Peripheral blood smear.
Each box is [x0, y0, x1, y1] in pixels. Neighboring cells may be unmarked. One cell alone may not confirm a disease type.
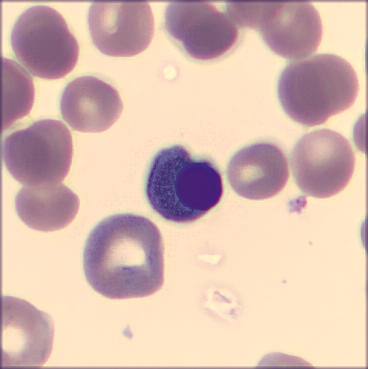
Erythroblast: [140, 142, 224, 223]